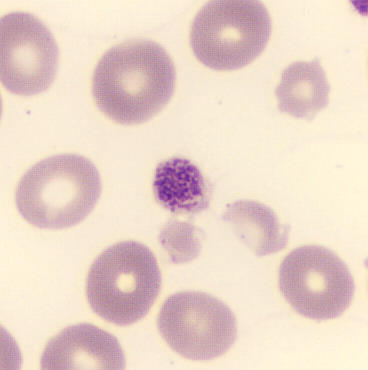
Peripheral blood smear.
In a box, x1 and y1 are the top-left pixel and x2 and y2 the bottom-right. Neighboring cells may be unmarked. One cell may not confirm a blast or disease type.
Giant platelet: x1=132 y1=142 x2=212 y2=207